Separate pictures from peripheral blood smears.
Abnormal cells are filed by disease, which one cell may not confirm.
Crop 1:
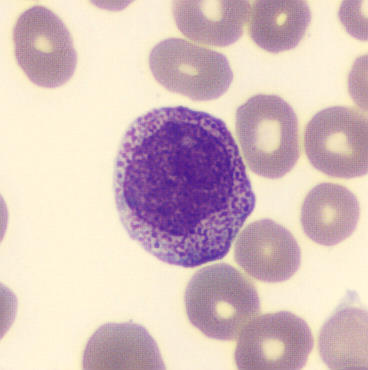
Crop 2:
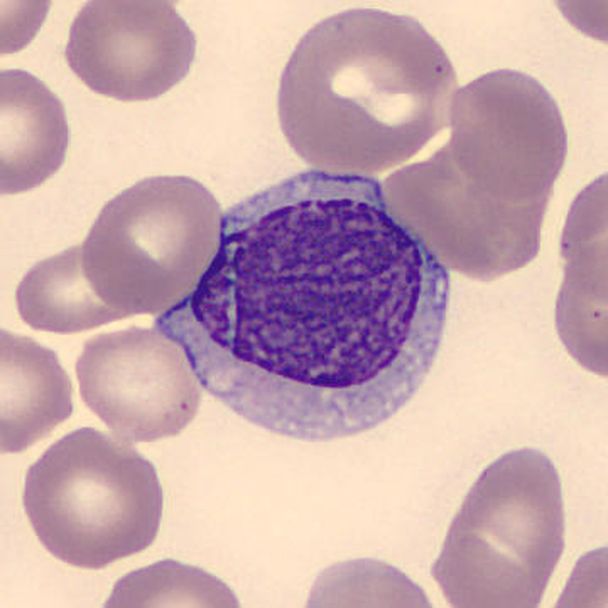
Crop 1: acute promyelocytic leukemia (AML-M3) cell
Crop 2: monoblast